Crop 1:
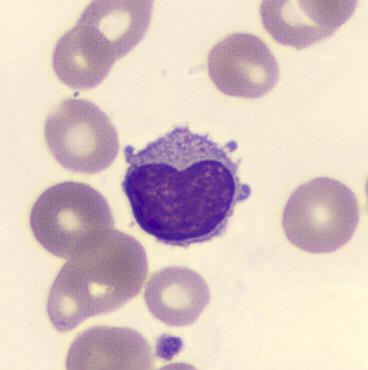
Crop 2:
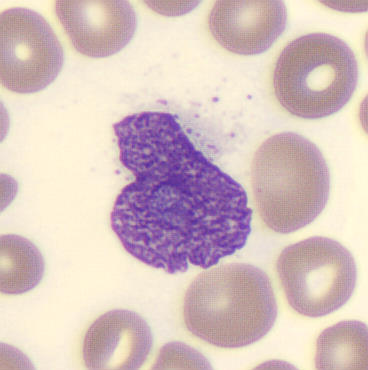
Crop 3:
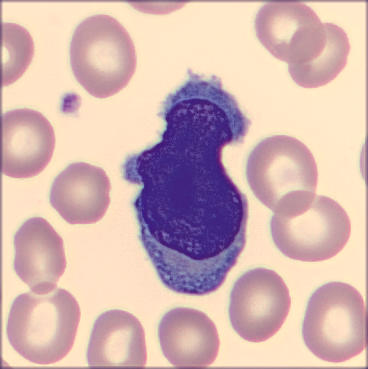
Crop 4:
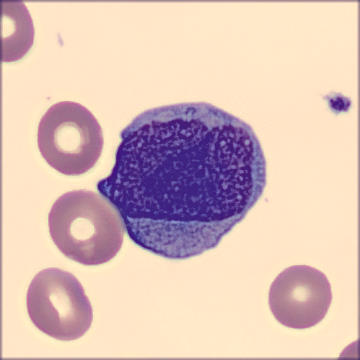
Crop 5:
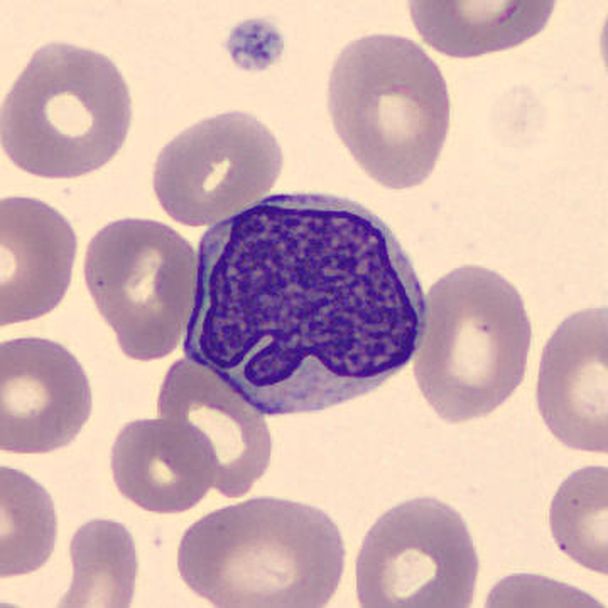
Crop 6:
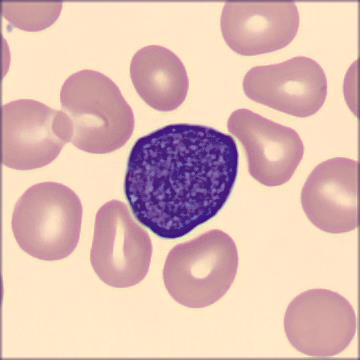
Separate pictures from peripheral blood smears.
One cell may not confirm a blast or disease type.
Crop 1: large granular lymphocyte
Crop 2: lysed cell
Crop 3: Sézary cell
Crop 4: acute promyelocytic leukemia (AML-M3) cell
Crop 5: lymphocyte
Crop 6: undifferentiated blast